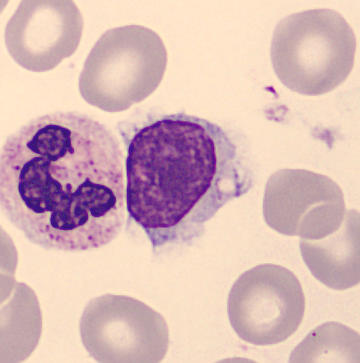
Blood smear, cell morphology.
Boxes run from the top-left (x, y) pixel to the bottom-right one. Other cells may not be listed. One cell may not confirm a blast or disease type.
Neutrophil: (0, 109) to (127, 254)